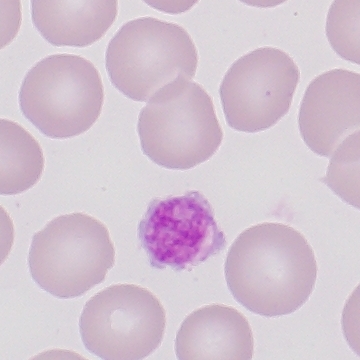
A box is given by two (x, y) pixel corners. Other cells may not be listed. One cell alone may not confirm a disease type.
Blood smear, cell morphology.
Giant platelet: (136, 189)-(223, 270)